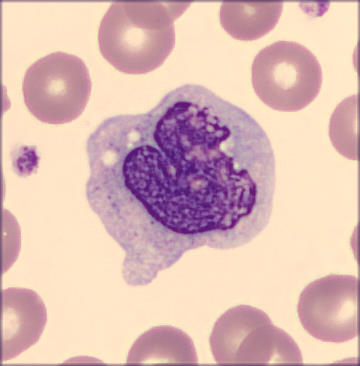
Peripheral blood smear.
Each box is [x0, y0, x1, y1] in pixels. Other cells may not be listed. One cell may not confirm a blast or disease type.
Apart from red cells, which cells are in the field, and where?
Monocyte: [85, 79, 277, 282]